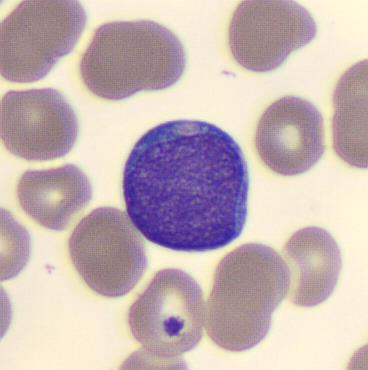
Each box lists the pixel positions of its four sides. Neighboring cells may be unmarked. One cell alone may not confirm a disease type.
Microscope photo of a blood film.
Myeloblast: left=119, top=115, right=255, bottom=256